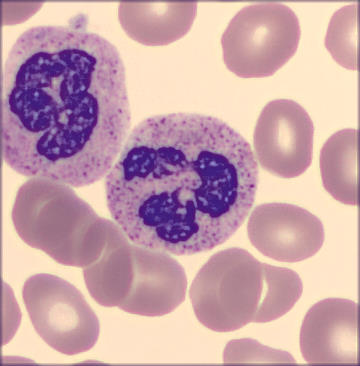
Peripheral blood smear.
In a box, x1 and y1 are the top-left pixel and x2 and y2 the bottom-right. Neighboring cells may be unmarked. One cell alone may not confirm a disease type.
Neutrophil: x1=0 y1=24 x2=132 y2=188
Neutrophil: x1=104 y1=111 x2=259 y2=258